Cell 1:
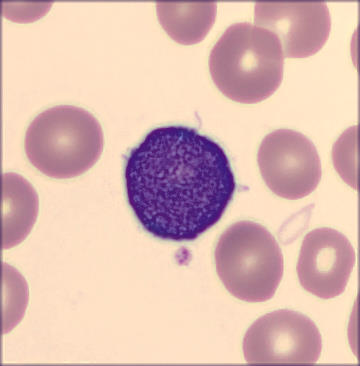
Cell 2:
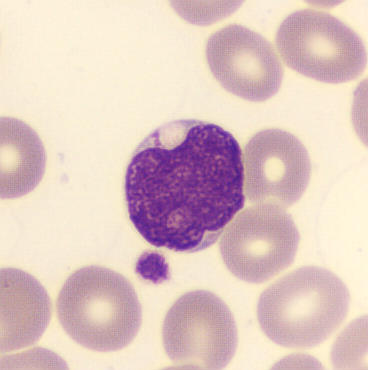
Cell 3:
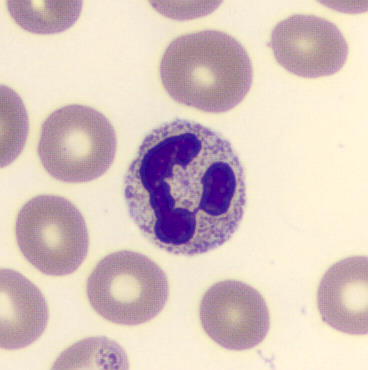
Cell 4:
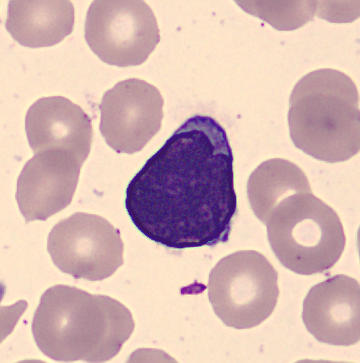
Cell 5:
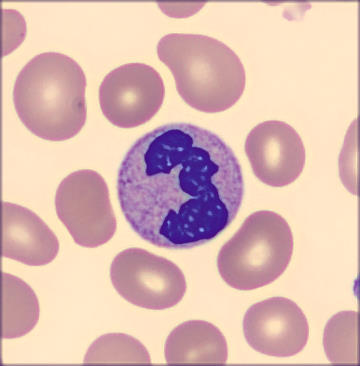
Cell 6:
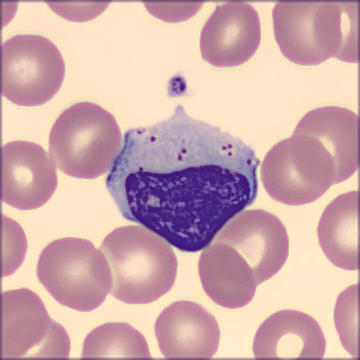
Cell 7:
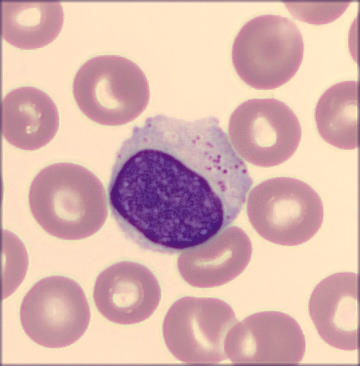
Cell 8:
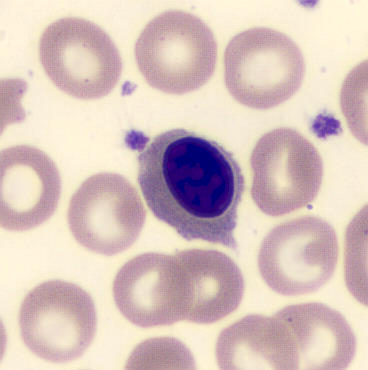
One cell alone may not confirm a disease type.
Cells from blood smears; they may come from different patients.
Cell 1: lymphoblast
Cell 2: myeloblast
Cell 3: neutrophil
Cell 4: Sézary cell
Cell 5: neutrophil
Cell 6: large granular lymphocyte
Cell 7: large granular lymphocyte
Cell 8: erythroblast